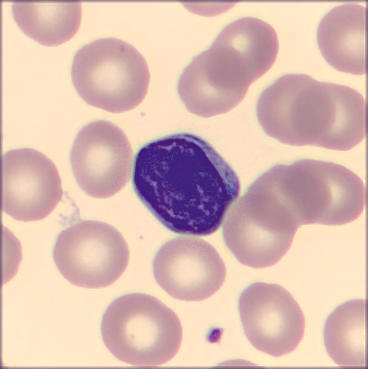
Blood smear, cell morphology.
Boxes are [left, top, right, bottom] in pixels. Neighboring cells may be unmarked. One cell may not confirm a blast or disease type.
Chronic lymphocytic leukemia cell: [131, 129, 240, 235]